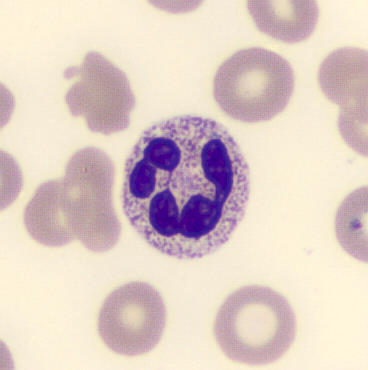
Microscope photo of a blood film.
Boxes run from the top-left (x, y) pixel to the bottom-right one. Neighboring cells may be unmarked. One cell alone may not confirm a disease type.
Neutrophil: (121, 112) to (254, 263)